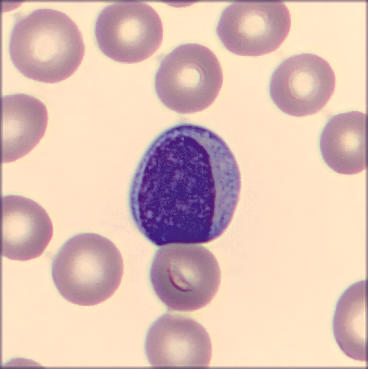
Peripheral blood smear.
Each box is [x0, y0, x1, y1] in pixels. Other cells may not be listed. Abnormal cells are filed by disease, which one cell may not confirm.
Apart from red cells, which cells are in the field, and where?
Lymphocyte: [127, 121, 242, 245]